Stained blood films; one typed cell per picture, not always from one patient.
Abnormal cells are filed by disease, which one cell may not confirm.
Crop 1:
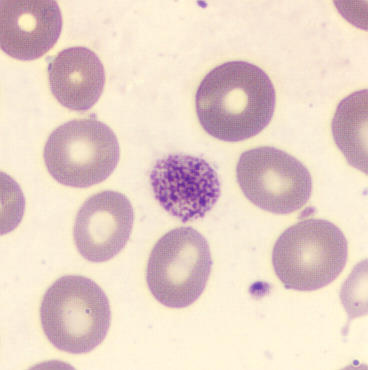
Giant platelet.
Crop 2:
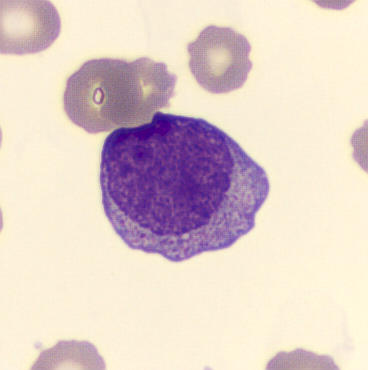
Acute promyelocytic leukemia (AML-M3) cell.
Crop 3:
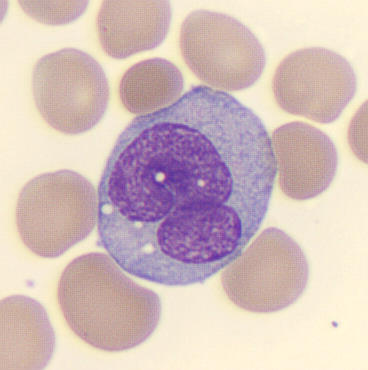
Monoblast.